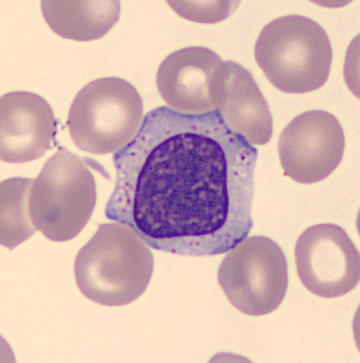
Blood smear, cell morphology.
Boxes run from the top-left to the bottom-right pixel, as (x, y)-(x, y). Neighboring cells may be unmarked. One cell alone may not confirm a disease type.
(107, 108)-(259, 262): large granular lymphocyte